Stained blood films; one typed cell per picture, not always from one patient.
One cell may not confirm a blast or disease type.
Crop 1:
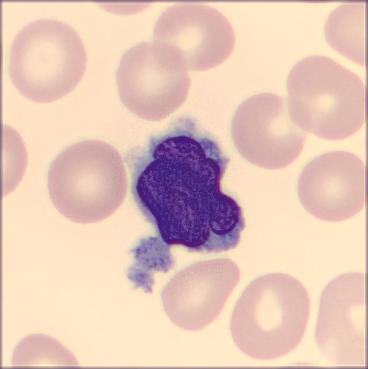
Sézary cell.
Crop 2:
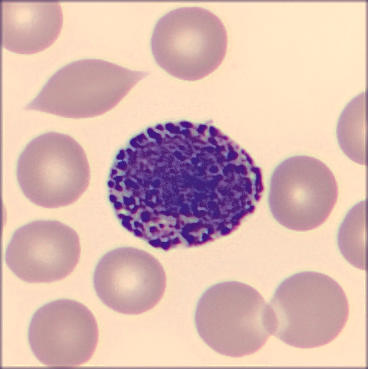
Basophil.
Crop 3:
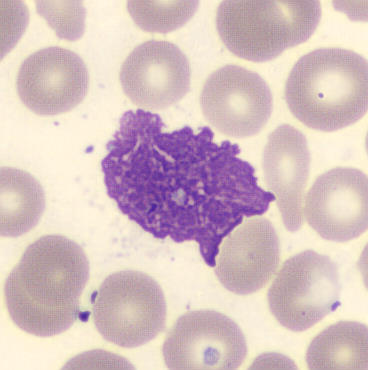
Lysed cell.
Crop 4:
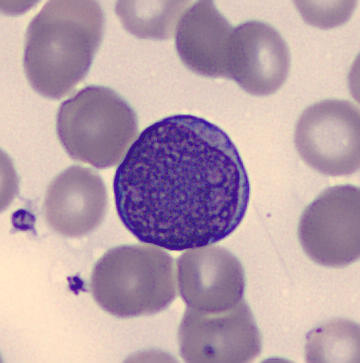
Monoblast.
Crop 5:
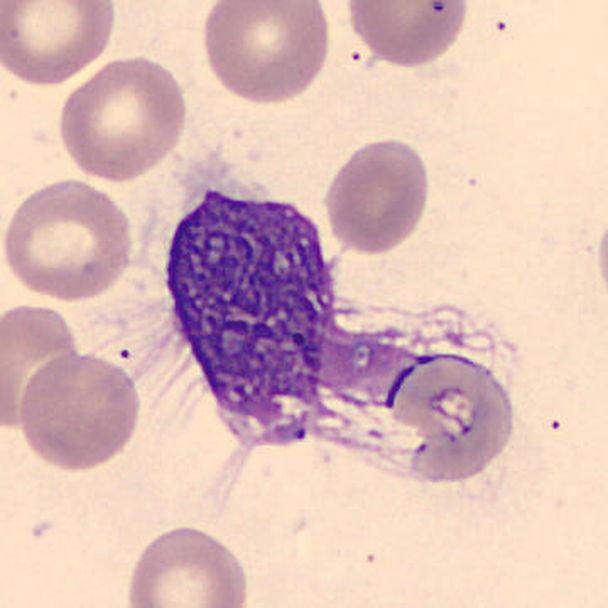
Lysed cell.
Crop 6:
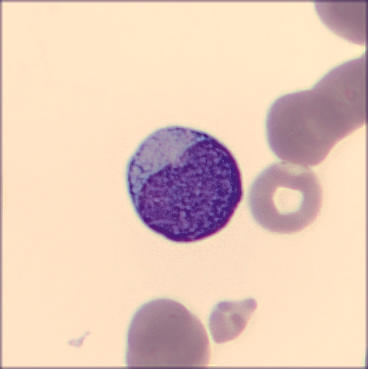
Myeloblast.